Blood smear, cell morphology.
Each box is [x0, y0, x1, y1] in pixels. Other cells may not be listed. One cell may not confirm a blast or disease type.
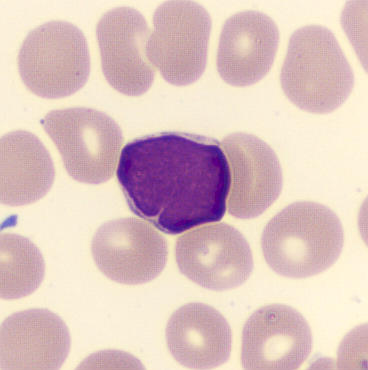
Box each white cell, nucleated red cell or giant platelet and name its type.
Follicular lymphoma cell: [117, 126, 231, 235]